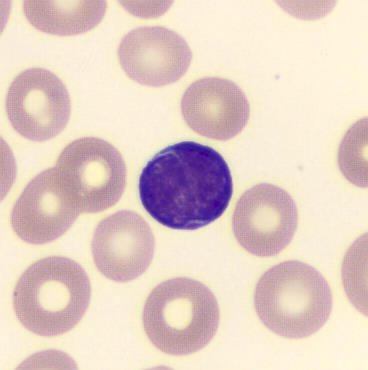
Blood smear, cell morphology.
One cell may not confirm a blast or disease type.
Cell type: mantle cell lymphoma cell.